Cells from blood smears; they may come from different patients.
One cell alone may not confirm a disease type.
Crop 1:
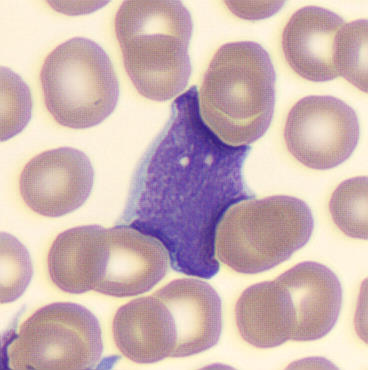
Mantle cell lymphoma cell.
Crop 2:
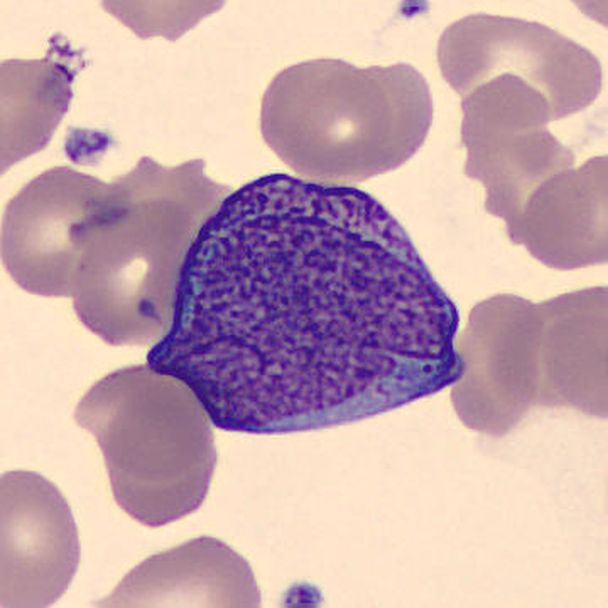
Lymphoblast.
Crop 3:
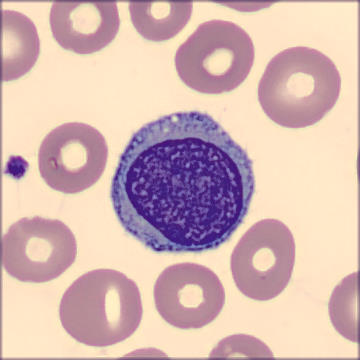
Mantle cell lymphoma cell.